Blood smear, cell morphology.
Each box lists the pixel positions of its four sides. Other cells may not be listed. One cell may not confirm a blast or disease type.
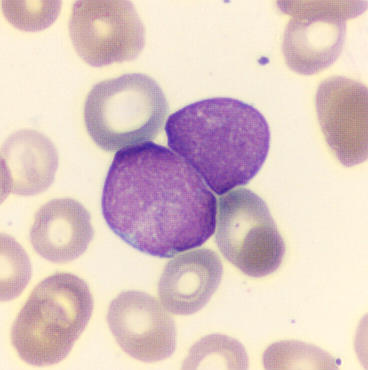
Lymphoblast: left=97, top=138, right=217, bottom=258
Lymphoblast: left=165, top=94, right=273, bottom=193